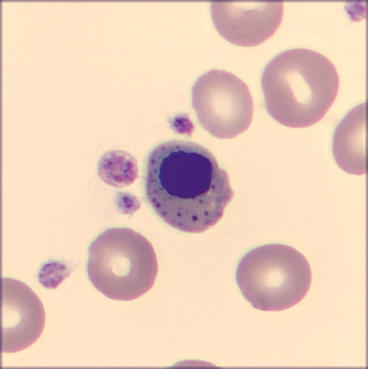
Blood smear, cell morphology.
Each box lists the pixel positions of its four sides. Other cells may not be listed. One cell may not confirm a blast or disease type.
Erythroblast: left=144, top=137, right=231, bottom=234